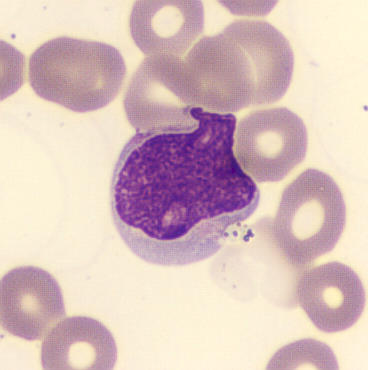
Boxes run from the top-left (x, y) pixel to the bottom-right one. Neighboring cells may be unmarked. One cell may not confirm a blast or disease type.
Blood smear, cell morphology.
Myeloblast: (106, 108) to (259, 268)